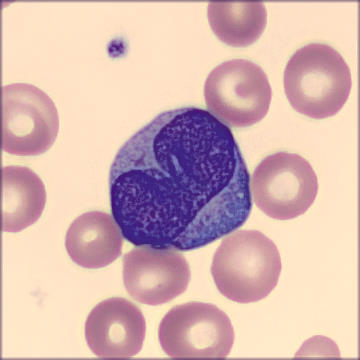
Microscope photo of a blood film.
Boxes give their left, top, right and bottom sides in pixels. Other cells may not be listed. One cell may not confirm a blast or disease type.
Acute promyelocytic leukemia (AML-M3) cell: left=106, top=103, right=253, bottom=251